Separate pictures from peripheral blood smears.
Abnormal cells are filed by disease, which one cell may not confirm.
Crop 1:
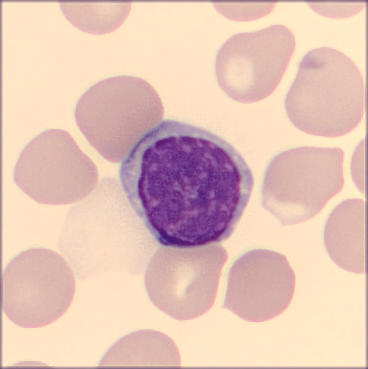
Lymphocyte.
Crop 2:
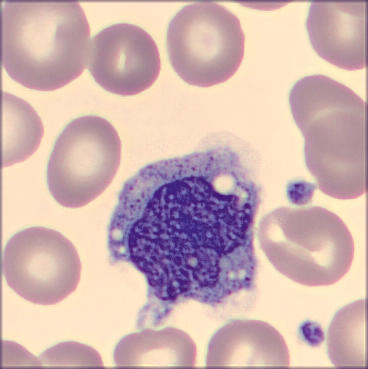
Monocyte.
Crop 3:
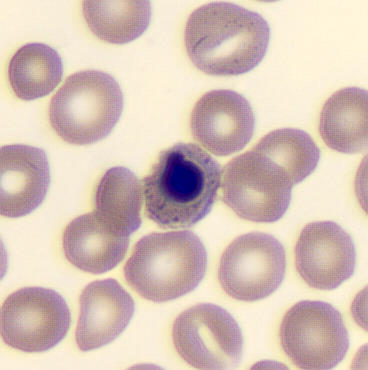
Erythroblast.
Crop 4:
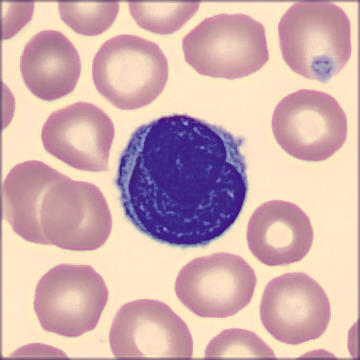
Sézary cell.